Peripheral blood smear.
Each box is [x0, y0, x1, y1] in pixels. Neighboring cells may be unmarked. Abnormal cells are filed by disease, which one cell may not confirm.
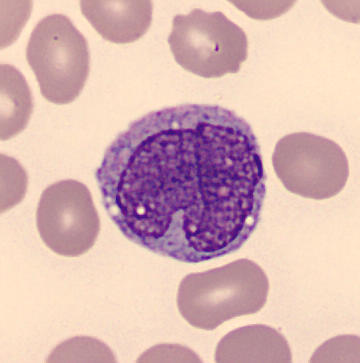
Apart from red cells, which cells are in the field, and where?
Monoblast: [93, 100, 269, 266]